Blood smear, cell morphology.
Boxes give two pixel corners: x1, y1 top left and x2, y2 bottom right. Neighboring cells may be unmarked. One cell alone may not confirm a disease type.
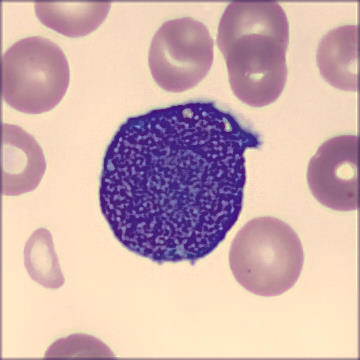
Undifferentiated blast: x1=95 y1=98 x2=258 y2=267